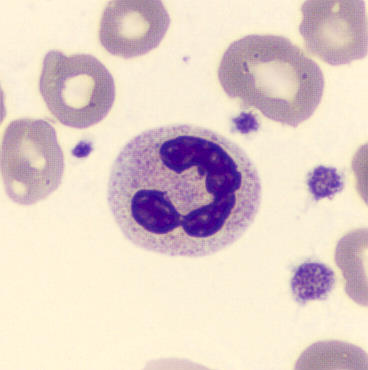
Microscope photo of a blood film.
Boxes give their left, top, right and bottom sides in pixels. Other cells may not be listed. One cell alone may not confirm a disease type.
Neutrophil: left=105, top=121, right=262, bottom=261